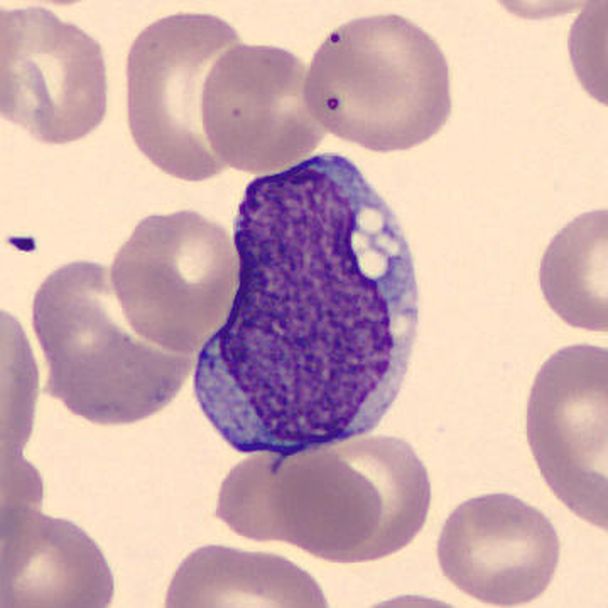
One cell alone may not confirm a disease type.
Microscope photo of a blood film.
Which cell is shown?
Myeloblast.